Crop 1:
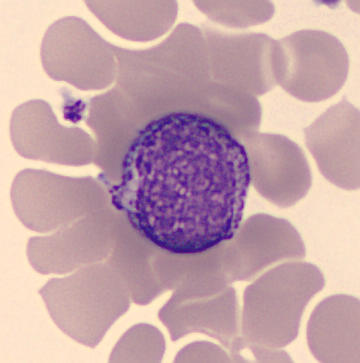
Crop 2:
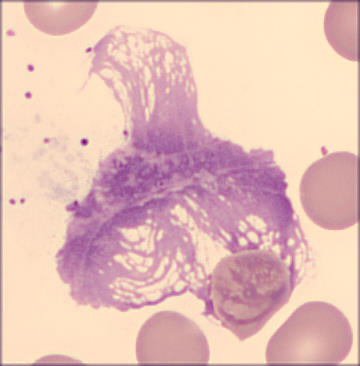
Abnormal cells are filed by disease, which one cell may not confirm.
Separate pictures from peripheral blood smears.
Crop 1: myelocyte
Crop 2: lysed cell